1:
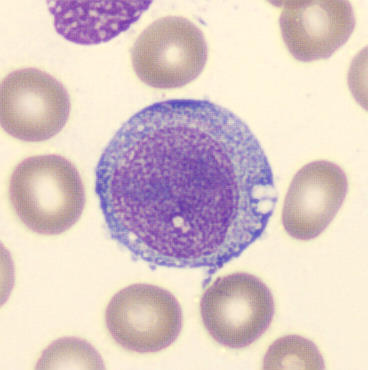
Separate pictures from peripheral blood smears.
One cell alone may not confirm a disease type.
Monoblast.
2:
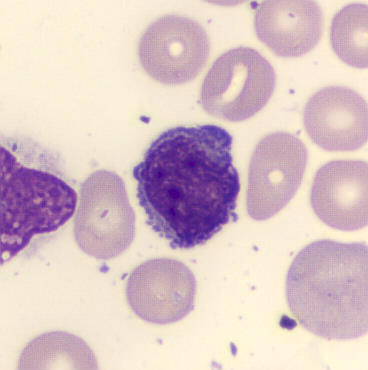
Lymphoblast.
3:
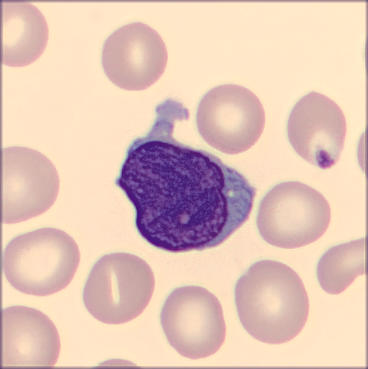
Sézary cell.
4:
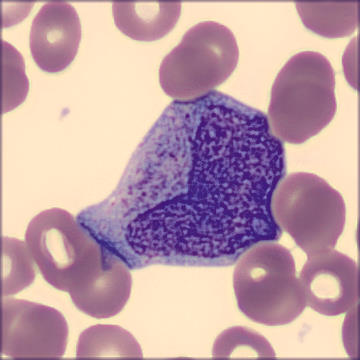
Acute promyelocytic leukemia (AML-M3) cell.
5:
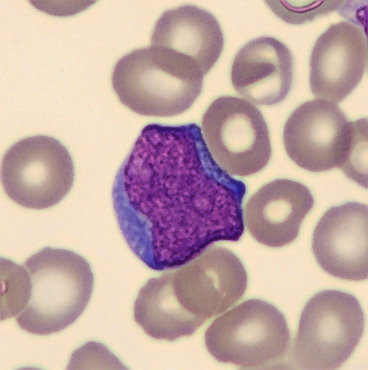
Undifferentiated blast.
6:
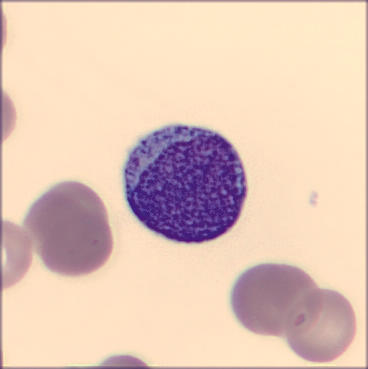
Myeloblast.